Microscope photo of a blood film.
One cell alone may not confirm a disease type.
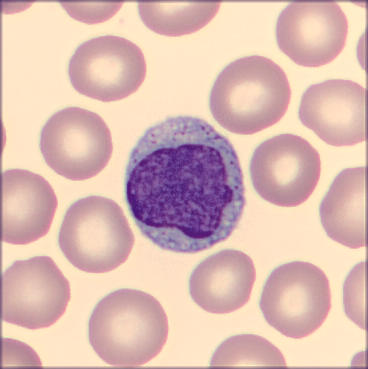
Lymphocyte.